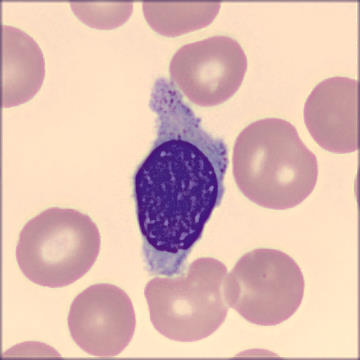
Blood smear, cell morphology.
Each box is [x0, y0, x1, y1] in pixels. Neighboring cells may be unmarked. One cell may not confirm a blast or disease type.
Large granular lymphocyte: [130, 73, 228, 283]